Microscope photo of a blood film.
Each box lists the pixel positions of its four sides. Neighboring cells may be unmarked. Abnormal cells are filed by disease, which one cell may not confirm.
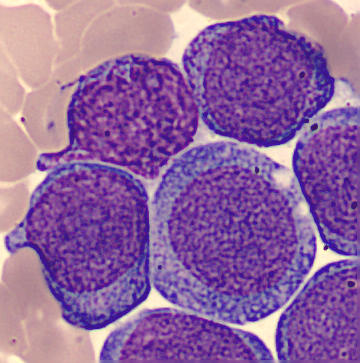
Monoblast: left=19, top=161, right=150, bottom=331
Monoblast: left=65, top=53, right=198, bottom=177
Monoblast: left=148, top=137, right=315, bottom=327
Monoblast: left=181, top=11, right=332, bottom=147
4 cells are marked: monoblast (4).